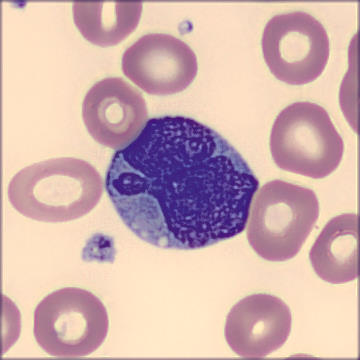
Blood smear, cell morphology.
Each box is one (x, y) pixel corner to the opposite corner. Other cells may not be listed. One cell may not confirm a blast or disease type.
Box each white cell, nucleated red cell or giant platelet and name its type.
Myeloblast: (102, 113) to (260, 253)